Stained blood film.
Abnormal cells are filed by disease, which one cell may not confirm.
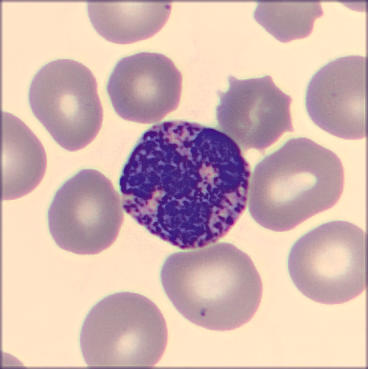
This is a basophil.